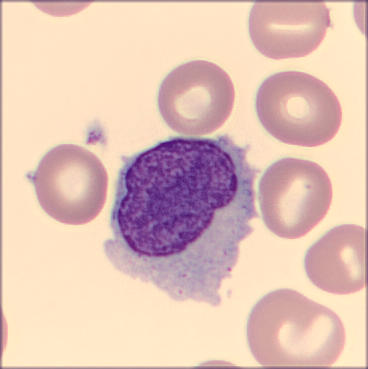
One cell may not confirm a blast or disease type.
Stained blood film.
This is a marginal zone lymphoma cell.